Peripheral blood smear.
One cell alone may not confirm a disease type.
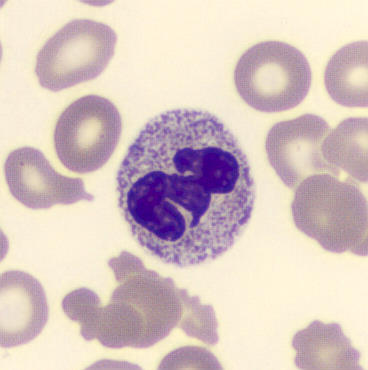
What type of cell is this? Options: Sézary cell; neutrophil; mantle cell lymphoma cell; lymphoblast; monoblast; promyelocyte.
The cell is a neutrophil.